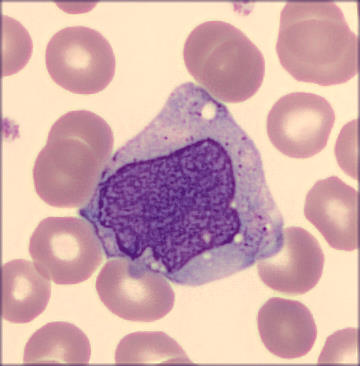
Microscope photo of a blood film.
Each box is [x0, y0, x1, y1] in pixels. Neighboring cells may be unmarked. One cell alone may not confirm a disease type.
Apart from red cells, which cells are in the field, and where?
Monocyte: [83, 83, 281, 289]